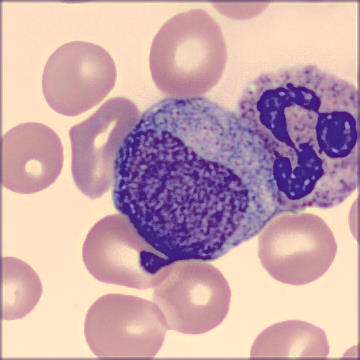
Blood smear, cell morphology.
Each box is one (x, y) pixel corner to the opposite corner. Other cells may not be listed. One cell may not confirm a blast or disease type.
Promyelocyte: (112, 94) to (276, 263)